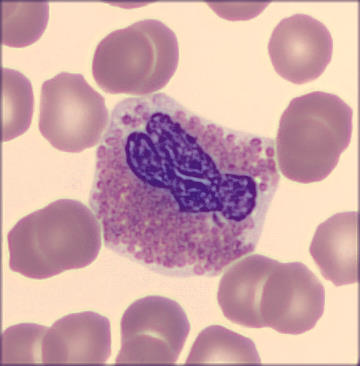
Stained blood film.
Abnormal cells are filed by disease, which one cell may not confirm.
Eosinophil.